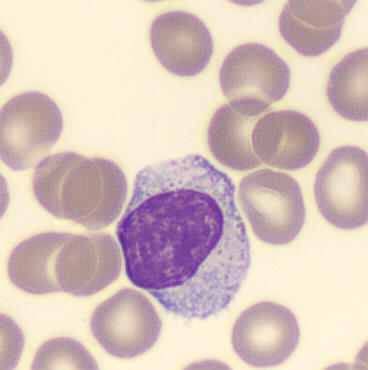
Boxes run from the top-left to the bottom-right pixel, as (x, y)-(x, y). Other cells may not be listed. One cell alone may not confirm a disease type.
Microscope photo of a blood film.
Large granular lymphocyte: (113, 151)-(254, 322)